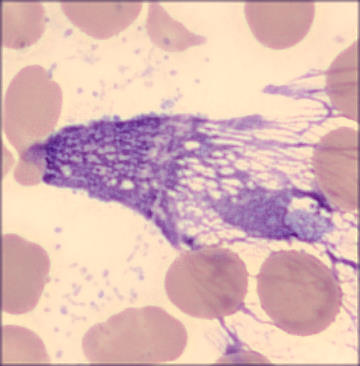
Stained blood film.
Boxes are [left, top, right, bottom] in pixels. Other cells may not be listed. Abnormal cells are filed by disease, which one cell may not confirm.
[37, 94, 333, 262]: lysed cell